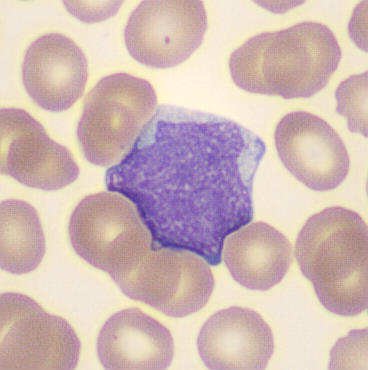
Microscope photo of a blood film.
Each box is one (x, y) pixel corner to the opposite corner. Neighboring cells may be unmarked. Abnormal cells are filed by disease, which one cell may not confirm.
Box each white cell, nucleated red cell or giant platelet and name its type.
Undifferentiated blast: (104, 100) to (269, 267)